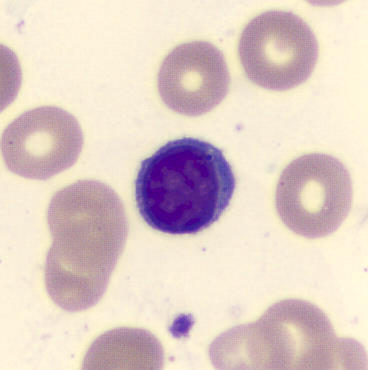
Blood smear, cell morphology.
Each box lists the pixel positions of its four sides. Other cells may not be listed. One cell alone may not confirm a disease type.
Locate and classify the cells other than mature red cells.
Lymphocyte: left=131, top=133, right=239, bottom=238